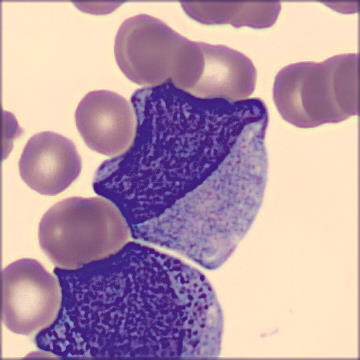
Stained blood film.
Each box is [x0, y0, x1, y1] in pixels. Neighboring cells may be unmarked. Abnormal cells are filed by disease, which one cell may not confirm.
Acute promyelocytic leukemia (AML-M3) cell: [92, 78, 271, 271]